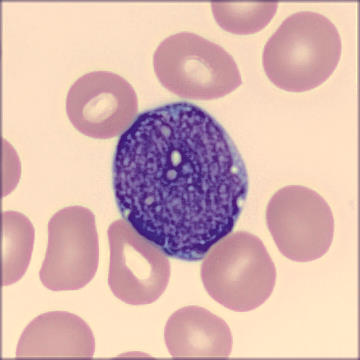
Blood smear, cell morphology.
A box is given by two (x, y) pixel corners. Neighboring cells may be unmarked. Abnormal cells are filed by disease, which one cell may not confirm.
(109, 101)-(249, 261): undifferentiated blast